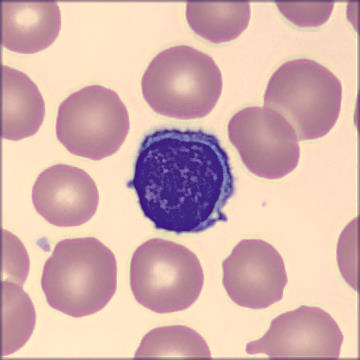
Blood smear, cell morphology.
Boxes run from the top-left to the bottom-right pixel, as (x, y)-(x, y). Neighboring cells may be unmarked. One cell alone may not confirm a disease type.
Chronic lymphocytic leukemia cell: (128, 123)-(236, 234)